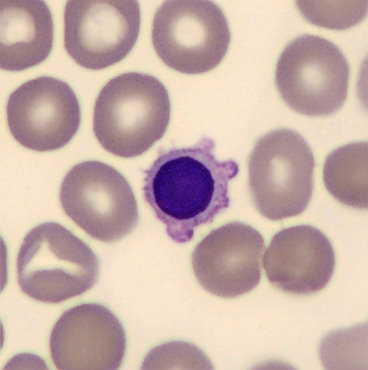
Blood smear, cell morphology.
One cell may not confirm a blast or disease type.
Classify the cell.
The cell is an erythroblast.